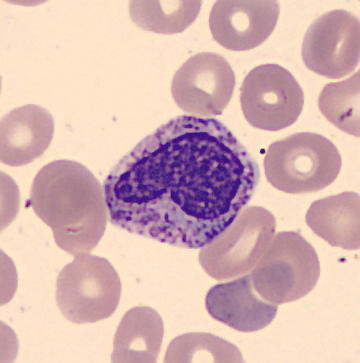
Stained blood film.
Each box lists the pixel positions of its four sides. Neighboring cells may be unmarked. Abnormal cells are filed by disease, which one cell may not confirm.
left=101, top=114, right=259, bottom=251: metamyelocyte